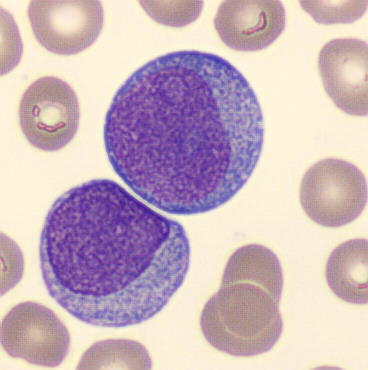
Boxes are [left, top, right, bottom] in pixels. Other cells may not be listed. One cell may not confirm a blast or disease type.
Microscope photo of a blood film.
Monoblast: [34, 191, 157, 331]
Monoblast: [100, 48, 268, 217]